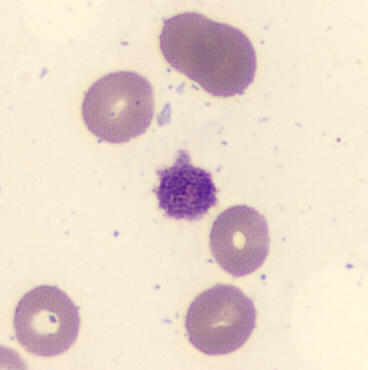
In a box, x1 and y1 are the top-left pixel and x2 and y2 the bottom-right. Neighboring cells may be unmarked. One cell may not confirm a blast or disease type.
Blood smear, cell morphology.
Giant platelet: x1=153 y1=154 x2=218 y2=222